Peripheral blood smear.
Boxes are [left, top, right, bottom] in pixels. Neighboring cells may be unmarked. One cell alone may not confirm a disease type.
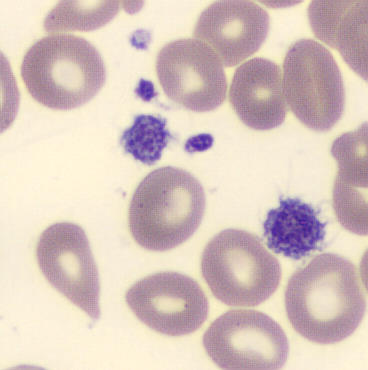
Giant platelet: [259, 196, 326, 258]